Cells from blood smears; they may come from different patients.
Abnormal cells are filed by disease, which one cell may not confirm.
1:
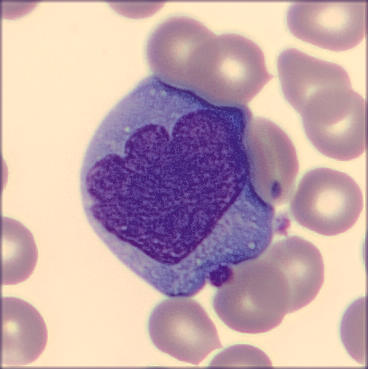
Hyperbasophilic/activated lymphocyte.
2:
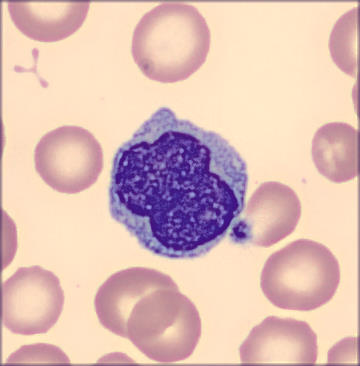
Follicular lymphoma cell.
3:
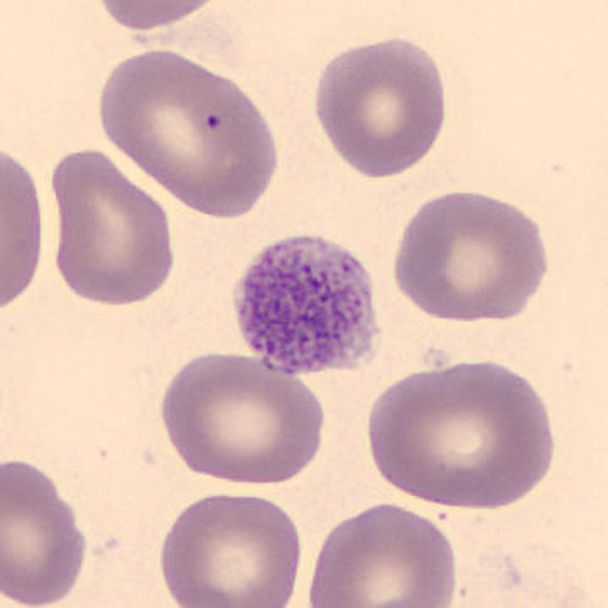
Giant platelet.